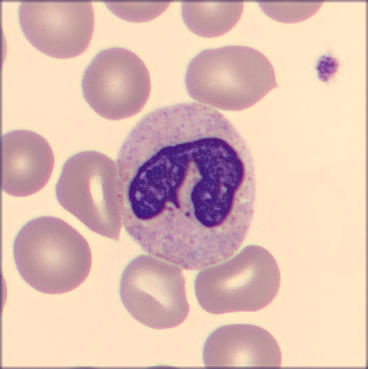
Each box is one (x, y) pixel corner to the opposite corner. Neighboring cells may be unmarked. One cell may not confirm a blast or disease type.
Stained blood film.
Neutrophil: (113, 102) to (258, 271)